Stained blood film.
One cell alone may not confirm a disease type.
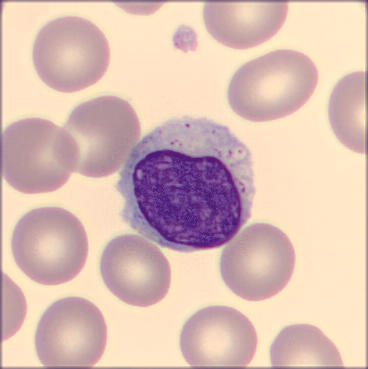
This is a large granular lymphocyte.